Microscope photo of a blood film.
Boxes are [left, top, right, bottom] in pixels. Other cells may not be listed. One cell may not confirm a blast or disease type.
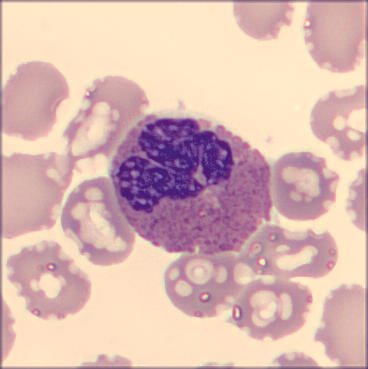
Eosinophil: [107, 108, 272, 254]